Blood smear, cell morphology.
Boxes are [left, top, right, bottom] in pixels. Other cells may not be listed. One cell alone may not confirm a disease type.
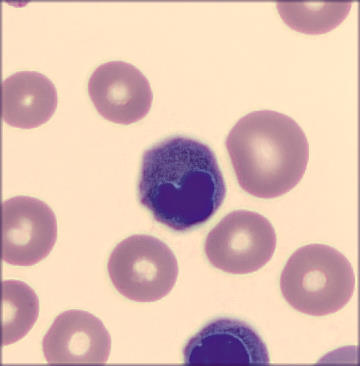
Erythroblast: [135, 134, 227, 231]
Erythroblast: [177, 316, 272, 364]